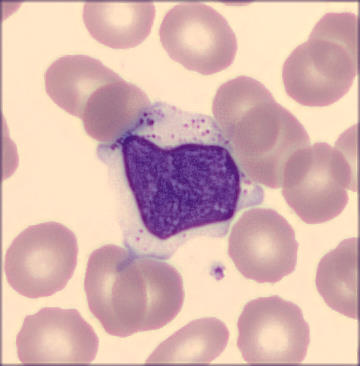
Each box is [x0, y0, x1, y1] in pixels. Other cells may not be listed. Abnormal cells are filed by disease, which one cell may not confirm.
Microscope photo of a blood film.
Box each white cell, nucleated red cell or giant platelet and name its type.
Large granular lymphocyte: [106, 99, 243, 256]